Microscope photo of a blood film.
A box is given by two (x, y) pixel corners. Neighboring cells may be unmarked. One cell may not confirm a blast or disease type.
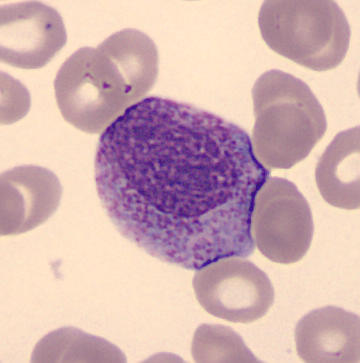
(92, 95)-(265, 273): promyelocyte